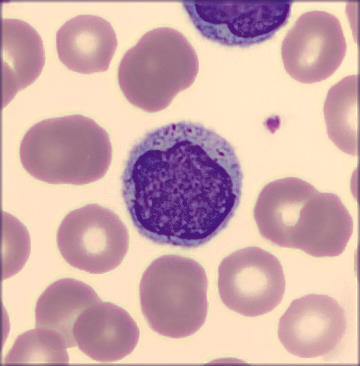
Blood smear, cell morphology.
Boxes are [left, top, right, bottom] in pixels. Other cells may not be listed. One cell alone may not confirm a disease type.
Large granular lymphocyte: [120, 119, 244, 250]